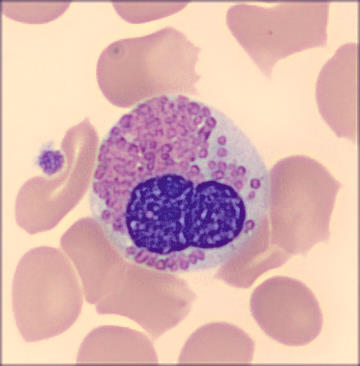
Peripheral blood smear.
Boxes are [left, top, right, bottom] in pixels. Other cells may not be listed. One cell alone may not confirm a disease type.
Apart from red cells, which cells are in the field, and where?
Eosinophil: [90, 95, 264, 278]